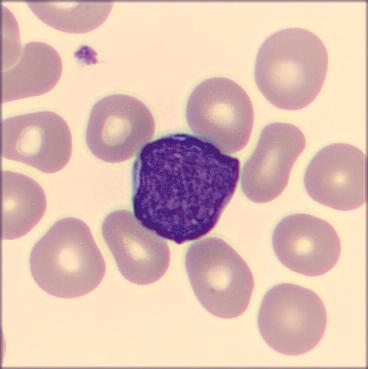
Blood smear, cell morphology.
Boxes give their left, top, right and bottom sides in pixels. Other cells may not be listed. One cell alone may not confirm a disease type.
left=128, top=131, right=240, bottom=245: chronic lymphocytic leukemia cell